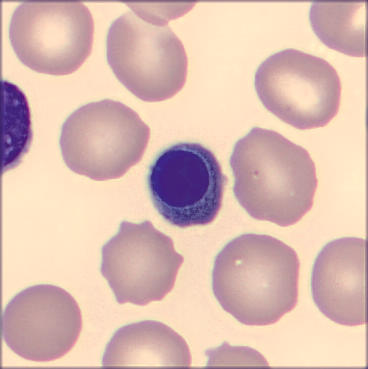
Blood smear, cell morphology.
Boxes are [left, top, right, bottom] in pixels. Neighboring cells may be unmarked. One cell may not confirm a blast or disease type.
[145, 139, 225, 227]: erythroblast